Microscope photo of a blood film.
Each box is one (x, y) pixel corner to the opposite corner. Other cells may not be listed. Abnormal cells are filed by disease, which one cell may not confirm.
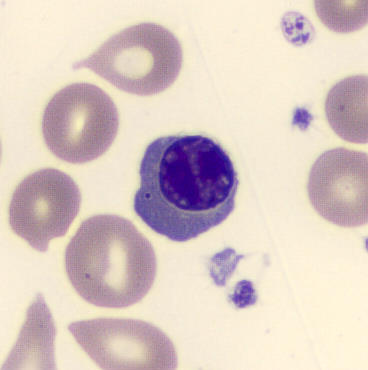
Erythroblast: (132, 130) to (241, 242)